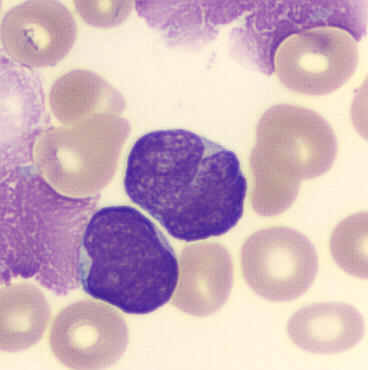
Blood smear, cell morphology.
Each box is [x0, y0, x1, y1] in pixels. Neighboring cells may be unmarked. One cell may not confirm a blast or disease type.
4 cells are marked: lysed cell (2) and mantle cell lymphoma cell (2).
Lysed cell: [0, 58, 62, 287]
Mantle cell lymphoma cell: [78, 204, 178, 315]
Mantle cell lymphoma cell: [122, 124, 249, 241]
Lysed cell: [144, 0, 352, 65]